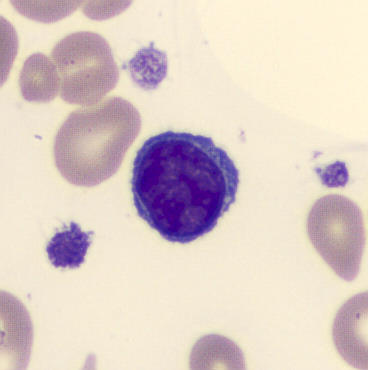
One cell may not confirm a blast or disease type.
Microscope photo of a blood film.
Lymphocyte.